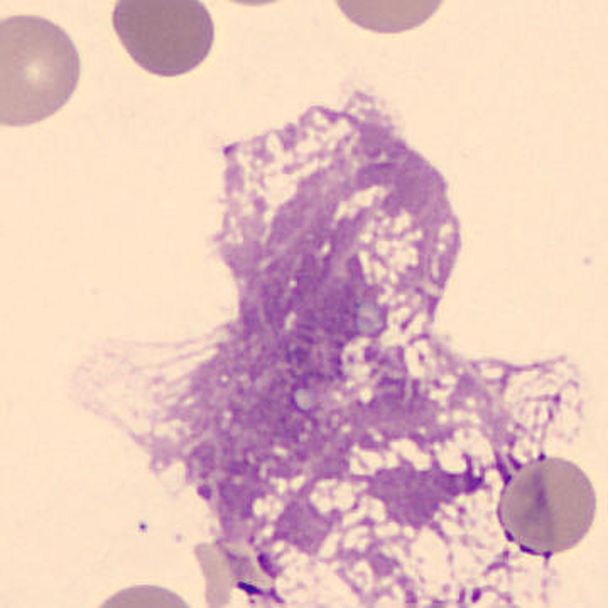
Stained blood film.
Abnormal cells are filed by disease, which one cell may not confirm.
Lysed cell.